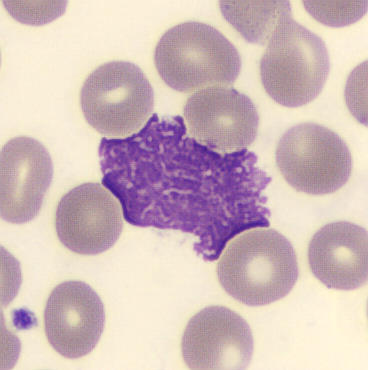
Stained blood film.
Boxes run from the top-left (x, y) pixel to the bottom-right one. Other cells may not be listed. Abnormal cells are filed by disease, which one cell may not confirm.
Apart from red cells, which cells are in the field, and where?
Lysed cell: (93, 112) to (275, 262)